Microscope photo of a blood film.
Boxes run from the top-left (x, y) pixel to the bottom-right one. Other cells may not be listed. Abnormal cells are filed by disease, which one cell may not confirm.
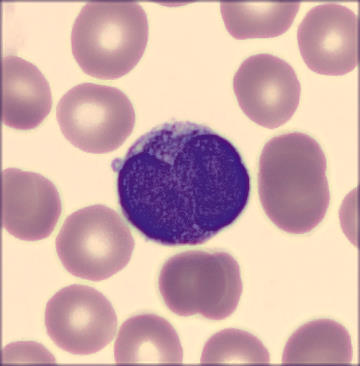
Acute promyelocytic leukemia (AML-M3) cell: (114, 118) to (252, 248)